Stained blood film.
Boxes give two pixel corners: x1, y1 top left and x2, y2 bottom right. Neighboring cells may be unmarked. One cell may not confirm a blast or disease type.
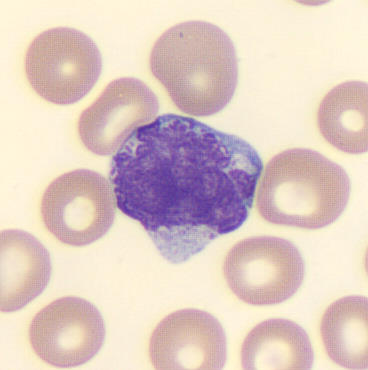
x1=104 y1=110 x2=264 y2=266: lymphoblast